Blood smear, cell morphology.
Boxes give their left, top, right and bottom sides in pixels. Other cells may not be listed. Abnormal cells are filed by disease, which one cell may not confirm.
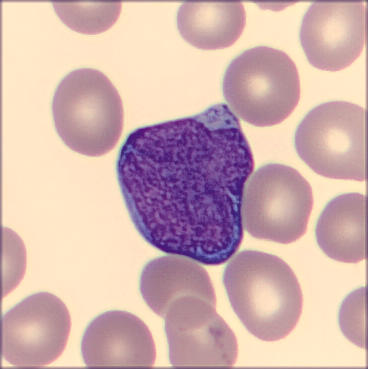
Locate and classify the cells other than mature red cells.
Myeloblast: left=114, top=105, right=256, bottom=265